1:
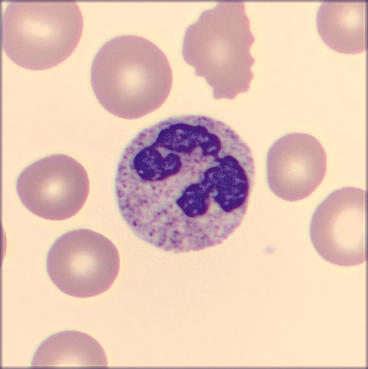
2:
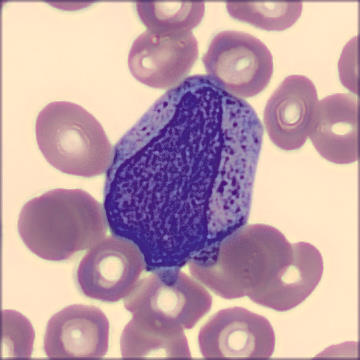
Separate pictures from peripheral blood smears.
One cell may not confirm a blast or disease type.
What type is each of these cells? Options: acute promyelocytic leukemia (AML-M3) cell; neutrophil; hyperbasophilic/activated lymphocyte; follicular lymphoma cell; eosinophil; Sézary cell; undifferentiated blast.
1: neutrophil
2: acute promyelocytic leukemia (AML-M3) cell